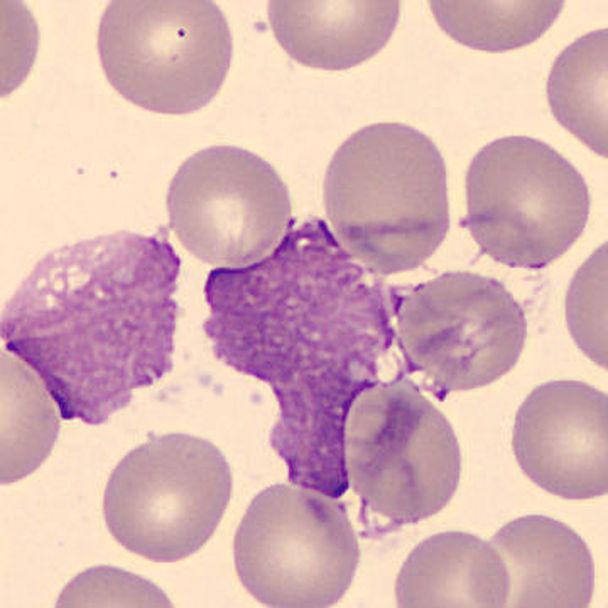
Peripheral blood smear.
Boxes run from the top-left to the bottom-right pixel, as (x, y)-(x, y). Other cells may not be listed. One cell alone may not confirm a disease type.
(2, 225)-(184, 424): lysed cell